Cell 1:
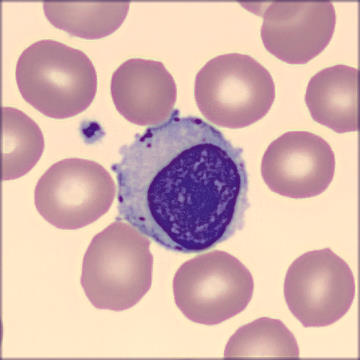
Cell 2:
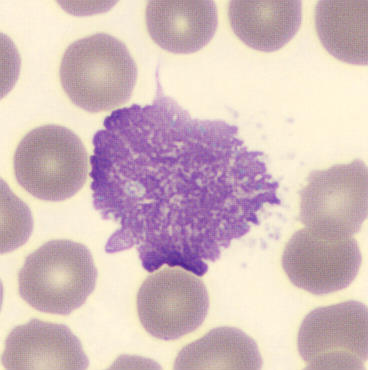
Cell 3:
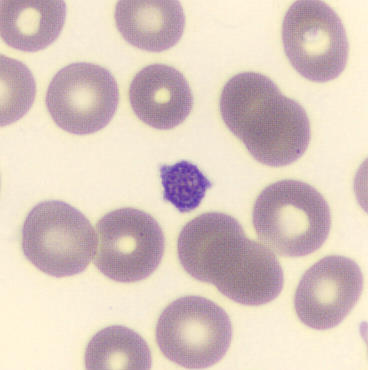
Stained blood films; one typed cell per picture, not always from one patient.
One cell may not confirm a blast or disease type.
Cell 1: large granular lymphocyte
Cell 2: lysed cell
Cell 3: giant platelet